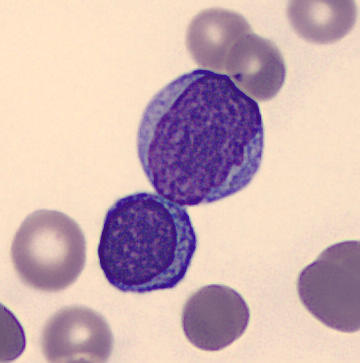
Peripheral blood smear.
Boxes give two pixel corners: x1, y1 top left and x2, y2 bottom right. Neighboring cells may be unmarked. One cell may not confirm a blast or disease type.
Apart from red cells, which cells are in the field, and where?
Basophil: x1=81 y1=188 x2=185 y2=294
Lymphoblast: x1=134 y1=67 x2=267 y2=210